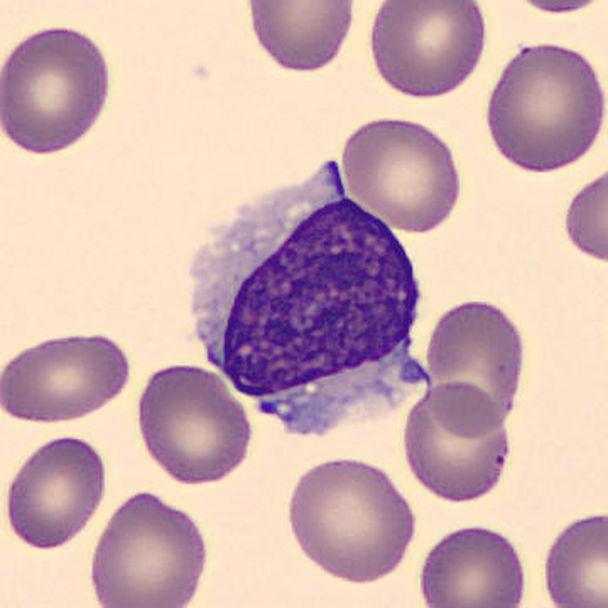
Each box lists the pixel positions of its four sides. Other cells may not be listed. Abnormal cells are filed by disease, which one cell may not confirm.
Blood smear, cell morphology.
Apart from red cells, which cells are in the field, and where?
Marginal zone lymphoma cell: left=190, top=164, right=424, bottom=439